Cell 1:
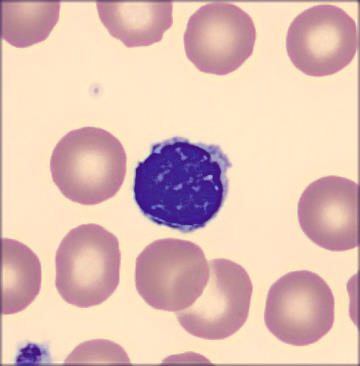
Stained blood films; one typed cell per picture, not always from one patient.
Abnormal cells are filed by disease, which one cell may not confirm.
Follicular lymphoma cell.
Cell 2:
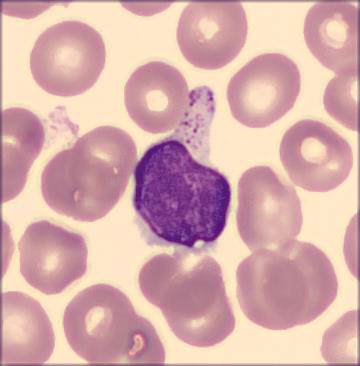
Large granular lymphocyte.